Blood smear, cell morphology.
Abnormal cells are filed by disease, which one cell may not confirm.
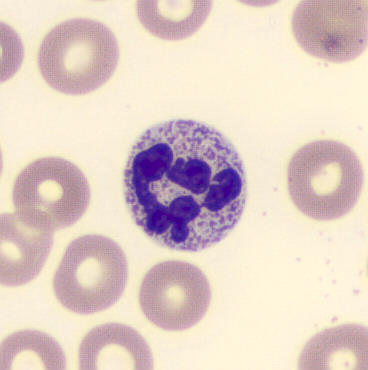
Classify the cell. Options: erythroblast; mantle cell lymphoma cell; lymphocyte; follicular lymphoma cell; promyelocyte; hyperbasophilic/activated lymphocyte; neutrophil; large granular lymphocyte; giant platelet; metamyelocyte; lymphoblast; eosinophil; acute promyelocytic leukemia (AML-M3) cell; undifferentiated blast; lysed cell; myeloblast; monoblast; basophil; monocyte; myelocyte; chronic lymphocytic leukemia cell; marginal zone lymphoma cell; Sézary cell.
Neutrophil.